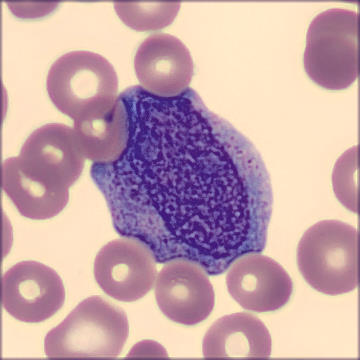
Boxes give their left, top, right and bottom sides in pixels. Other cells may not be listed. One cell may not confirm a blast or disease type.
Microscope photo of a blood film.
left=89, top=77, right=274, bottom=278: acute promyelocytic leukemia (AML-M3) cell